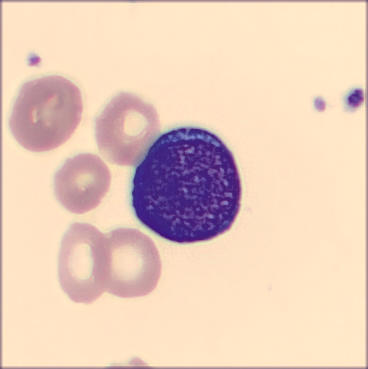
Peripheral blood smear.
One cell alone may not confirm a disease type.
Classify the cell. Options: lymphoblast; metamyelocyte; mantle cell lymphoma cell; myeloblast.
Lymphoblast.